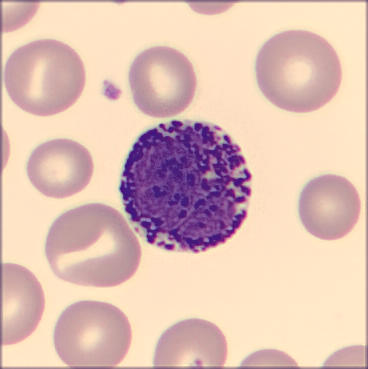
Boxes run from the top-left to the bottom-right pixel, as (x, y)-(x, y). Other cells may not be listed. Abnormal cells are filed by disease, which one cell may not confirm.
Blood smear, cell morphology.
Basophil: (116, 117)-(254, 255)